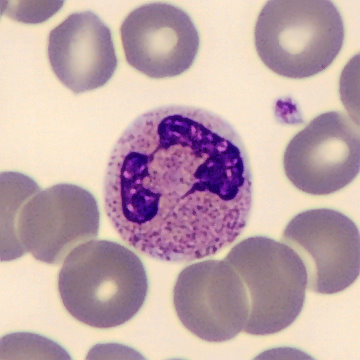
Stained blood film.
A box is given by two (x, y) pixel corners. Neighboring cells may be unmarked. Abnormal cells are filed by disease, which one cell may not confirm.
(100, 104)-(254, 262): neutrophil